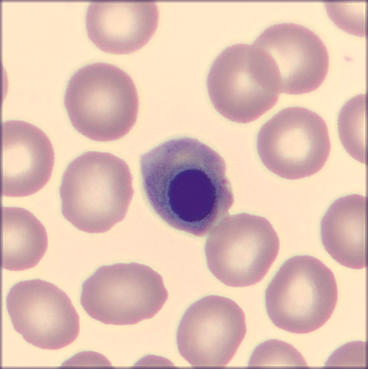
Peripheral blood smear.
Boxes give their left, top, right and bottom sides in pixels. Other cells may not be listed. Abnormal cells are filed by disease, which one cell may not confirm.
left=141, top=135, right=232, bottom=237: erythroblast